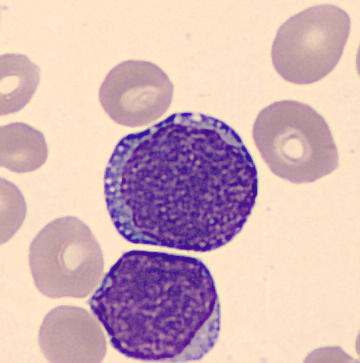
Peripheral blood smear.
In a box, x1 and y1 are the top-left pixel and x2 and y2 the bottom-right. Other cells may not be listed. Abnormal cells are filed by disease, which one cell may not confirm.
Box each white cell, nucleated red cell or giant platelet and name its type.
Lymphoblast: x1=88 y1=243 x2=222 y2=362
Lymphoblast: x1=100 y1=109 x2=261 y2=256